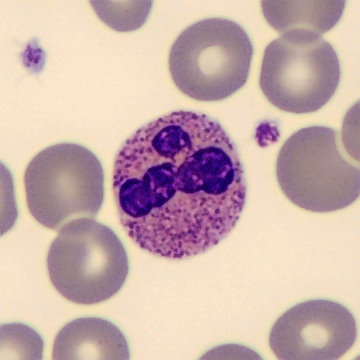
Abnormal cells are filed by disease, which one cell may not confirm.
Blood smear, cell morphology.
Classified as a neutrophil.